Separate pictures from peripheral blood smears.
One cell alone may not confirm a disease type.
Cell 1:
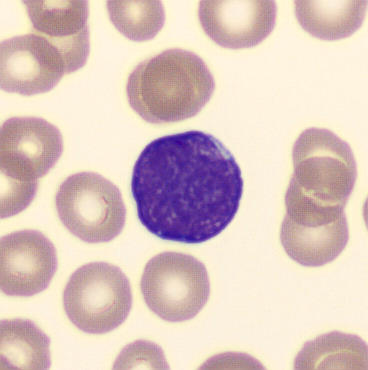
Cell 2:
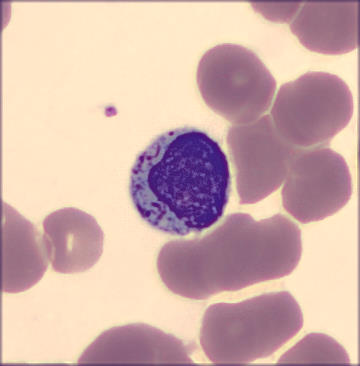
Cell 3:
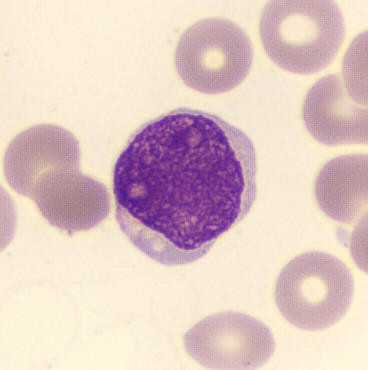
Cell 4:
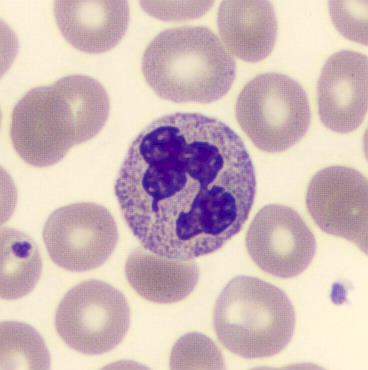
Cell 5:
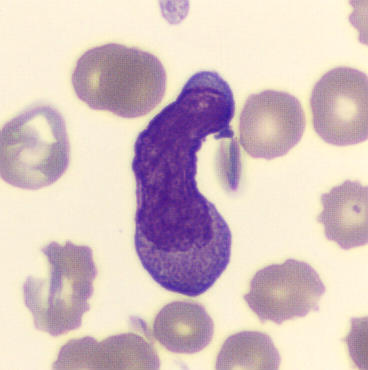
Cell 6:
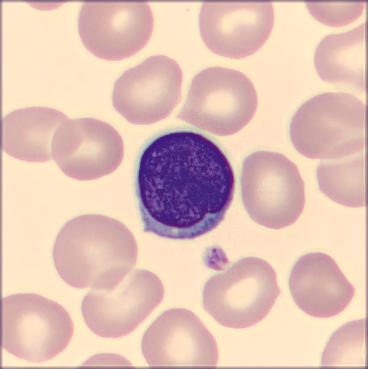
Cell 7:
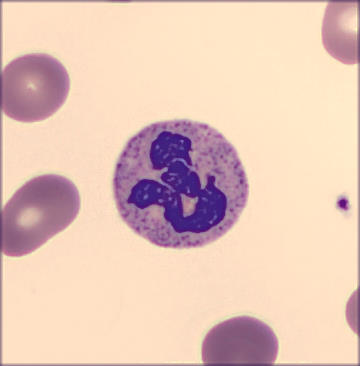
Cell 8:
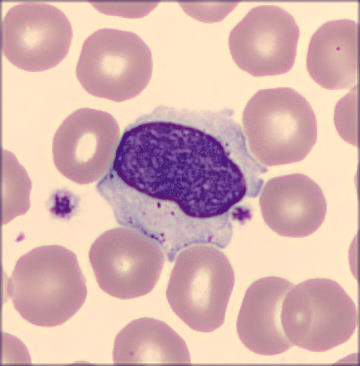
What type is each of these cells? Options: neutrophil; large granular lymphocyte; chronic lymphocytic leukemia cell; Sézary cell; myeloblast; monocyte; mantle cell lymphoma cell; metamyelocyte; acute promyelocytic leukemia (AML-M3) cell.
Cell 1: mantle cell lymphoma cell
Cell 2: large granular lymphocyte
Cell 3: myeloblast
Cell 4: neutrophil
Cell 5: acute promyelocytic leukemia (AML-M3) cell
Cell 6: Sézary cell
Cell 7: neutrophil
Cell 8: large granular lymphocyte